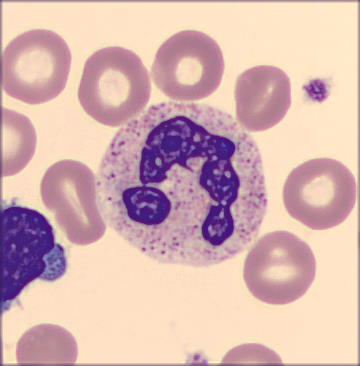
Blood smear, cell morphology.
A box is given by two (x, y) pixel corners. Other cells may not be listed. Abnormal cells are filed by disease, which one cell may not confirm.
(95, 97)-(269, 269): neutrophil